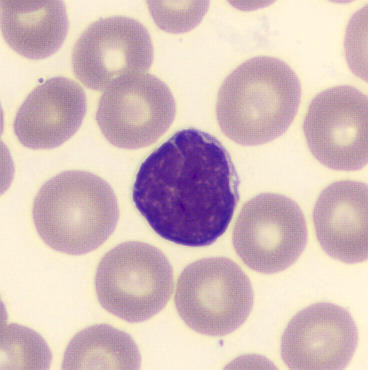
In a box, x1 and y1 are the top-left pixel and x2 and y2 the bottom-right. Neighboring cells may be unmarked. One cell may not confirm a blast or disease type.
Stained blood film.
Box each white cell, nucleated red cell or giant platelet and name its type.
Follicular lymphoma cell: x1=130 y1=125 x2=242 y2=248